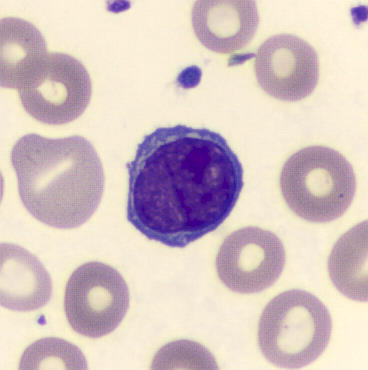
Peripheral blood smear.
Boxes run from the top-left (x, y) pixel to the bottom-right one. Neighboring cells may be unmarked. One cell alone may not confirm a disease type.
Lymphocyte: (124, 122) to (245, 249)